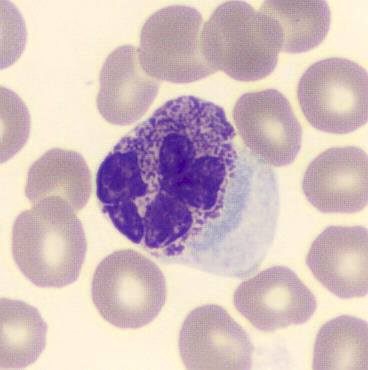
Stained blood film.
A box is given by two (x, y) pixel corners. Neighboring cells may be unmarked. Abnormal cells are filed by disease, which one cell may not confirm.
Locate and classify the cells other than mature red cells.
Neutrophil: (95, 92)-(259, 272)